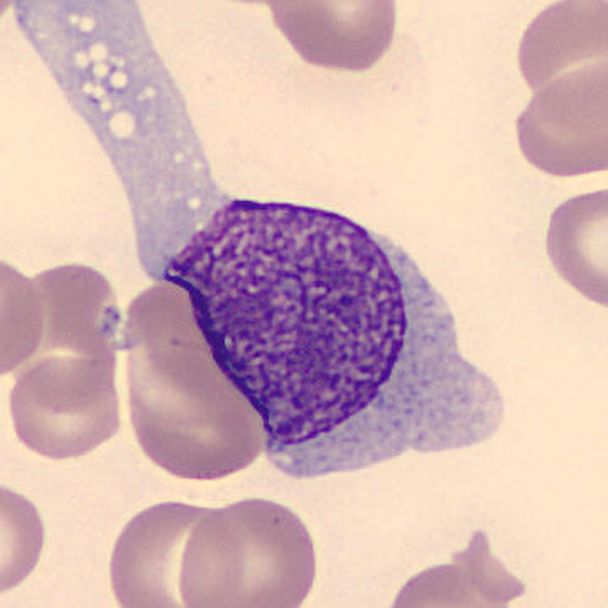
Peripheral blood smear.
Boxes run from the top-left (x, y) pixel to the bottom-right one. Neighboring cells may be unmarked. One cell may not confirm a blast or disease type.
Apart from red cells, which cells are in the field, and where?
Myeloblast: (180, 197) to (499, 479)